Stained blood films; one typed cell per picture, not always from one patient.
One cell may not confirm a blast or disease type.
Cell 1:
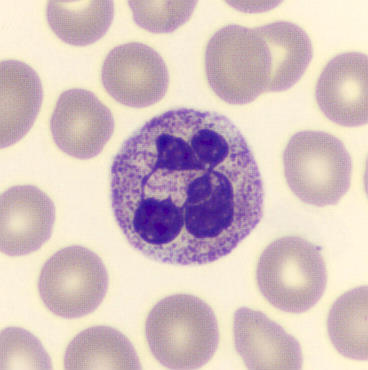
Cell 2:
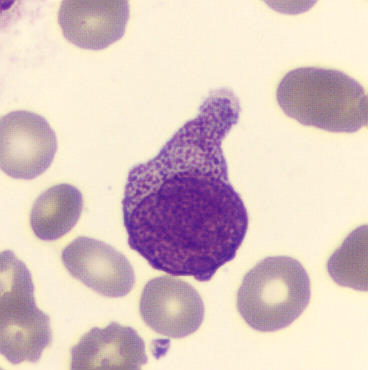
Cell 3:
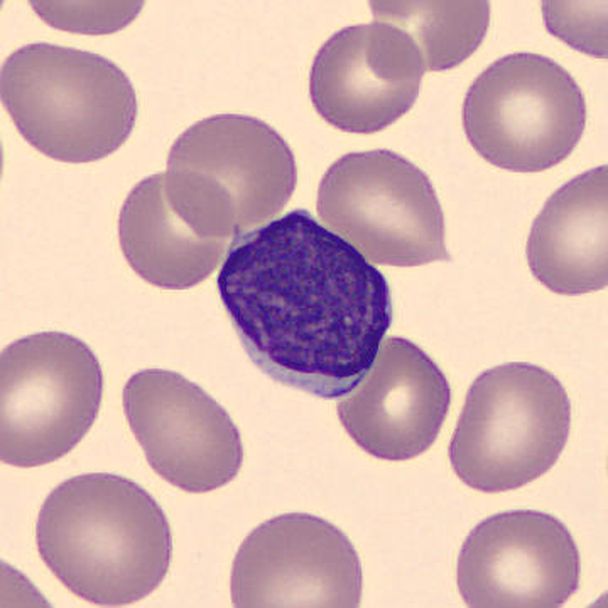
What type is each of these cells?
Cell 1: neutrophil
Cell 2: acute promyelocytic leukemia (AML-M3) cell
Cell 3: chronic lymphocytic leukemia cell